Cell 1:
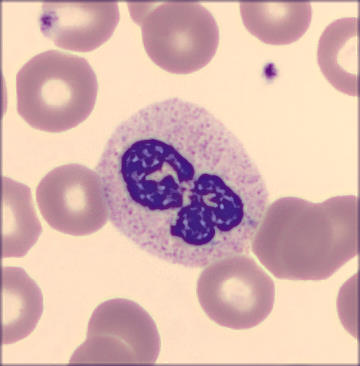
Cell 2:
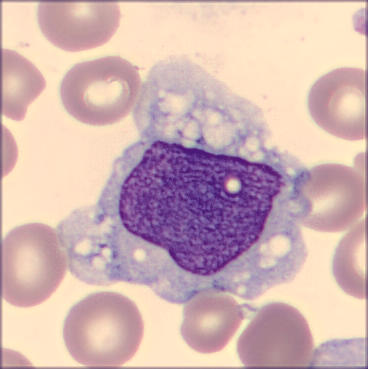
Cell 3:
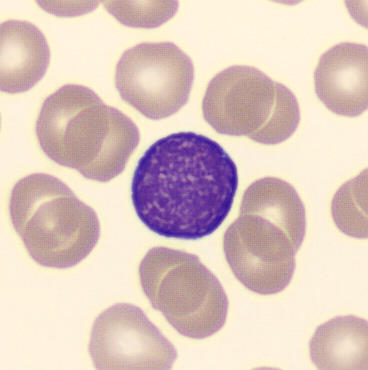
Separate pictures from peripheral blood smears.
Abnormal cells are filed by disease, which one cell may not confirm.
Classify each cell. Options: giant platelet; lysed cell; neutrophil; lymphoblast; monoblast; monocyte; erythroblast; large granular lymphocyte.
Cell 1: neutrophil
Cell 2: monoblast
Cell 3: lymphoblast